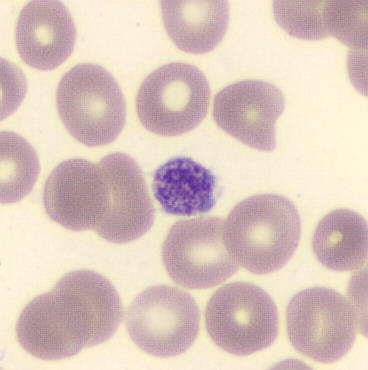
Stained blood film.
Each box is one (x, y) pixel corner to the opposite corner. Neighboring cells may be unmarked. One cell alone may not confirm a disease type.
(151, 154) to (221, 217): giant platelet